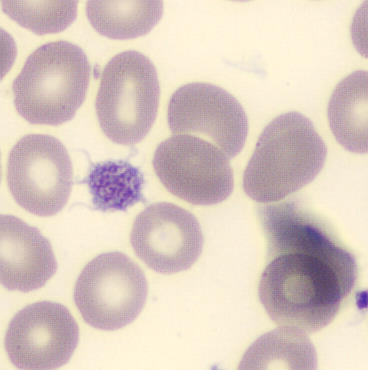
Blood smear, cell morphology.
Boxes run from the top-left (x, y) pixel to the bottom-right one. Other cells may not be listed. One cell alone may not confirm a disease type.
Giant platelet: (69, 140) to (156, 222)